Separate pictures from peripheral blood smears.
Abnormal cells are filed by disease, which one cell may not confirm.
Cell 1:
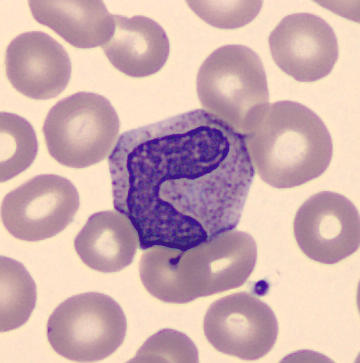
Metamyelocyte.
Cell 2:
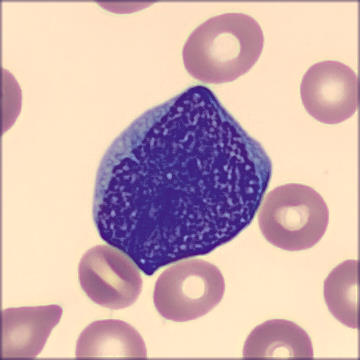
Undifferentiated blast.
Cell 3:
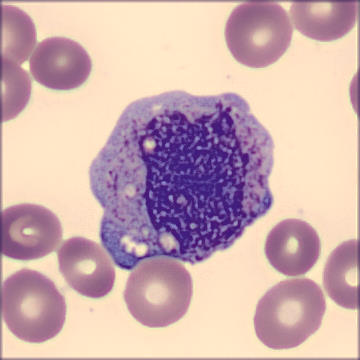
Acute promyelocytic leukemia (AML-M3) cell.